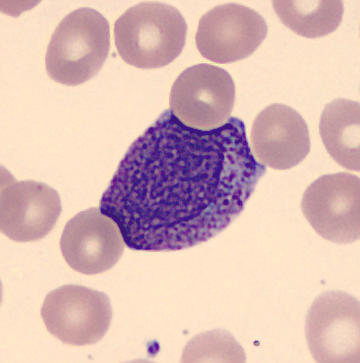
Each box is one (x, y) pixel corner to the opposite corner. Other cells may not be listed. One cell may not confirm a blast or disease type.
Blood smear, cell morphology.
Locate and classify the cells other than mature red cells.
Myelocyte: (99, 104) to (264, 253)